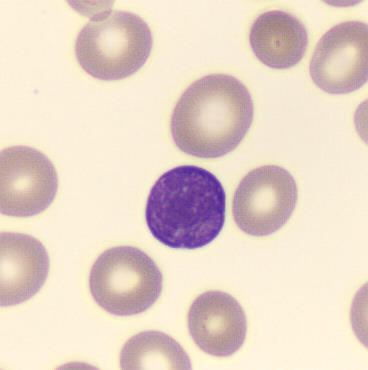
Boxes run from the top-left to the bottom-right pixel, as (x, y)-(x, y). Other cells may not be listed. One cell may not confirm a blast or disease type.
Blood smear, cell morphology.
Follicular lymphoma cell: (142, 162)-(228, 252)